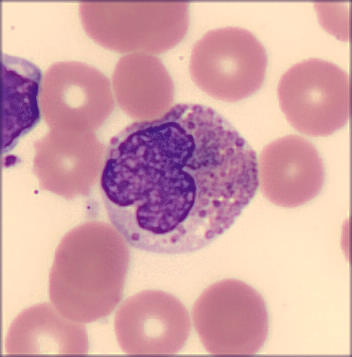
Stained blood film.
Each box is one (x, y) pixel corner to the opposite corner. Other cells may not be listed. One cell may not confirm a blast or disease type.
(0, 52) to (43, 154): eosinophil
(98, 102) to (259, 256): eosinophil